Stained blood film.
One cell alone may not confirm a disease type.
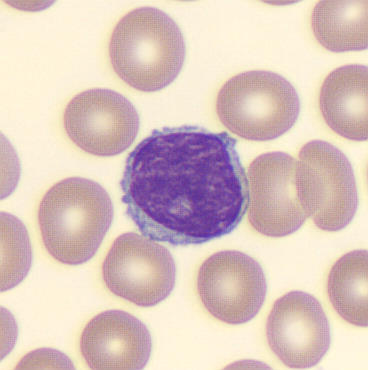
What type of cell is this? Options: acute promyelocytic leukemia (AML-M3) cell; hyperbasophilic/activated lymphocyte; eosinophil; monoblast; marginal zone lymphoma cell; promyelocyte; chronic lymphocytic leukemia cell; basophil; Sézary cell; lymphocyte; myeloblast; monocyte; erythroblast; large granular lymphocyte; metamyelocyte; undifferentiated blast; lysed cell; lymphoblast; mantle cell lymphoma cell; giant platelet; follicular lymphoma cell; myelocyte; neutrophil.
Mantle cell lymphoma cell.